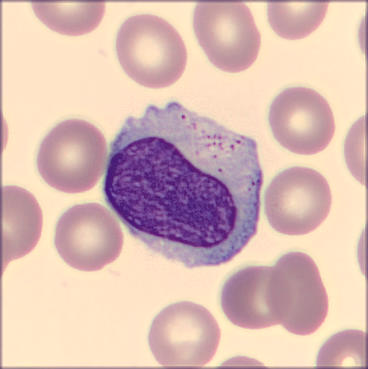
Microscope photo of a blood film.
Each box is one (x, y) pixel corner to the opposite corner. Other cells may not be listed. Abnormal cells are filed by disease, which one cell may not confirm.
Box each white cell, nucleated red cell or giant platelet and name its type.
Large granular lymphocyte: (101, 101) to (262, 270)